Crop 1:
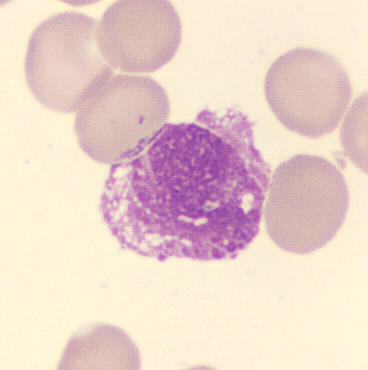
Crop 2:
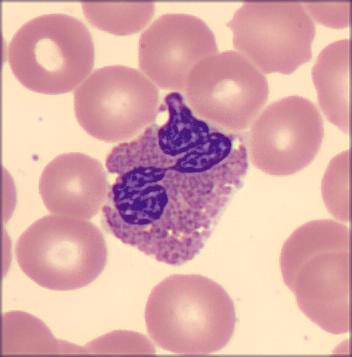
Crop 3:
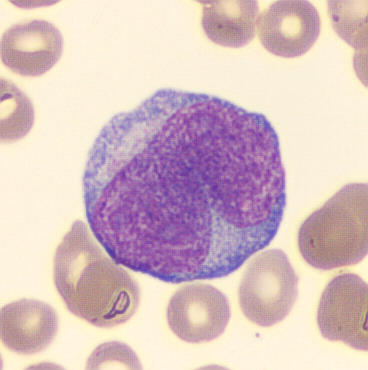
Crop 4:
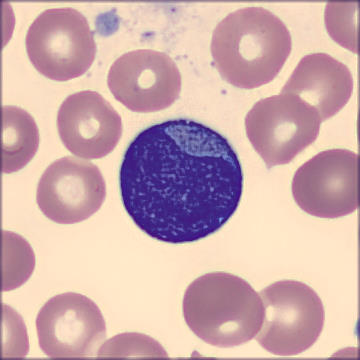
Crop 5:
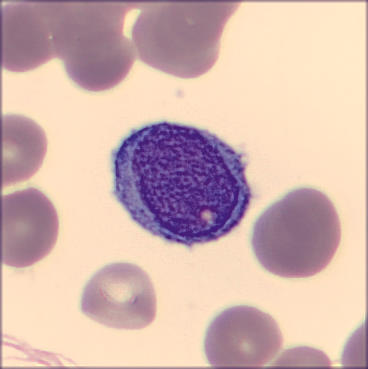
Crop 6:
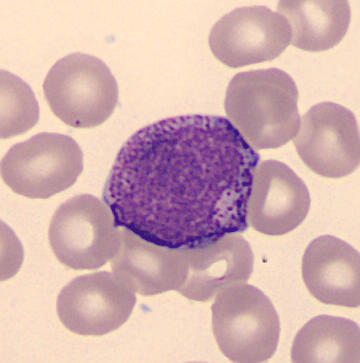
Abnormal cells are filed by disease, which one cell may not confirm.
Separate pictures from peripheral blood smears.
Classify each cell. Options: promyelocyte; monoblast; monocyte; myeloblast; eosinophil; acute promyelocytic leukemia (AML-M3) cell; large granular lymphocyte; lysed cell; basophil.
Crop 1: lysed cell
Crop 2: eosinophil
Crop 3: acute promyelocytic leukemia (AML-M3) cell
Crop 4: myeloblast
Crop 5: myeloblast
Crop 6: myeloblast